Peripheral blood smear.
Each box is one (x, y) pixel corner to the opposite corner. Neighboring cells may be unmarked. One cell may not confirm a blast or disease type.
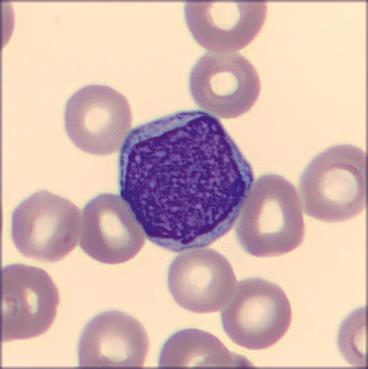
Myeloblast: (115, 106) to (254, 253)